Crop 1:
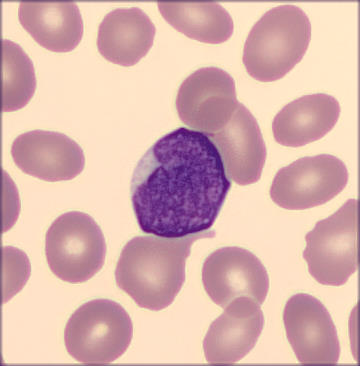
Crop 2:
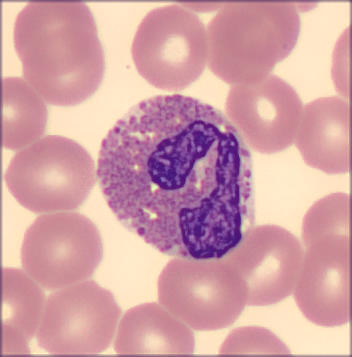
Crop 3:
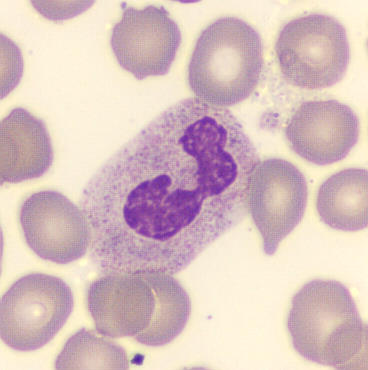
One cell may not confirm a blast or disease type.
Separate pictures from peripheral blood smears.
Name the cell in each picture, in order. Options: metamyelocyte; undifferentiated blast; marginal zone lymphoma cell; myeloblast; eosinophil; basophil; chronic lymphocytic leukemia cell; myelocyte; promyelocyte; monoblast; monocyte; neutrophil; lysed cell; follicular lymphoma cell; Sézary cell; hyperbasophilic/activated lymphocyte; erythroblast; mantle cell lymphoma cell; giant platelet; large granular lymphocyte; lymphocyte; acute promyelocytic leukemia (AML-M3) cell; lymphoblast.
Crop 1: lymphoblast
Crop 2: eosinophil
Crop 3: neutrophil